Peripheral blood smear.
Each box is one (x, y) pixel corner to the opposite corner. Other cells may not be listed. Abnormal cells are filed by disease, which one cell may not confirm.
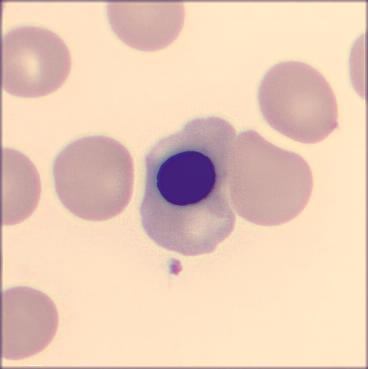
Erythroblast: (138, 117) to (237, 256)